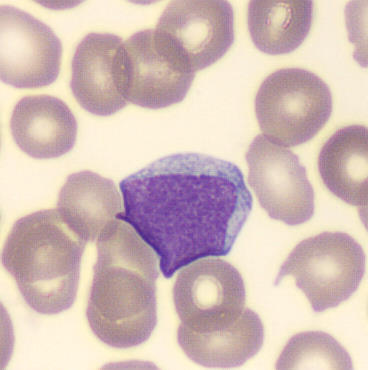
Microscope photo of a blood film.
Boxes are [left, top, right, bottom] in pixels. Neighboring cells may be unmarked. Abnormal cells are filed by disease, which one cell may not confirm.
[118, 147, 257, 278]: undifferentiated blast